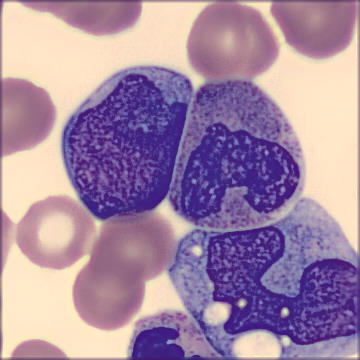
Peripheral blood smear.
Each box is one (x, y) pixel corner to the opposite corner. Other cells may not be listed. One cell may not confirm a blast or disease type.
(60, 66) to (192, 220): myeloblast